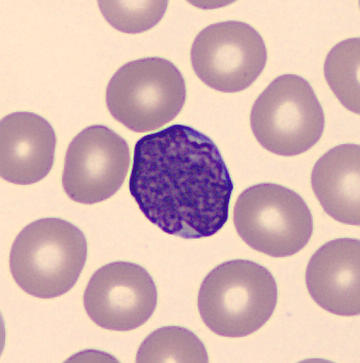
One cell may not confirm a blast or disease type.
Peripheral blood smear.
Classified as a lymphoblast.